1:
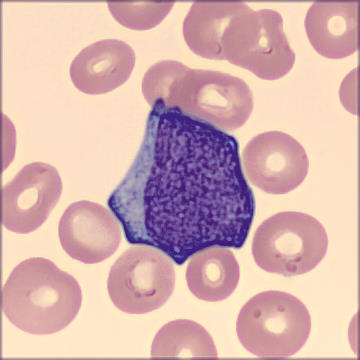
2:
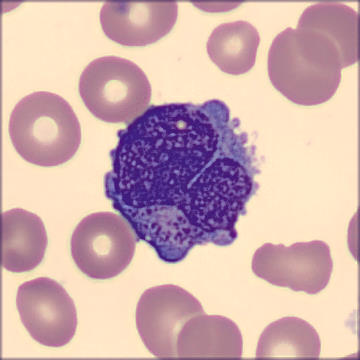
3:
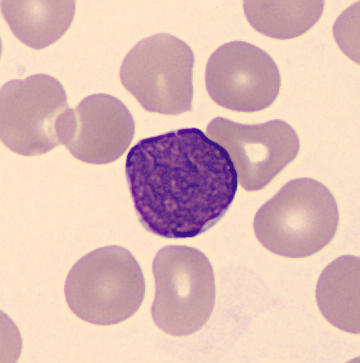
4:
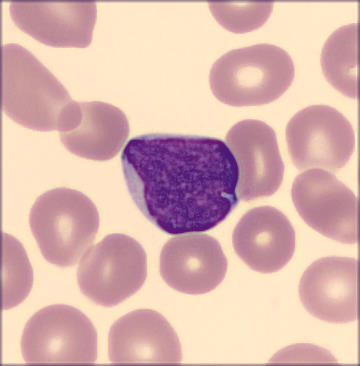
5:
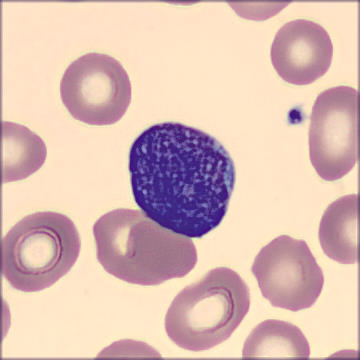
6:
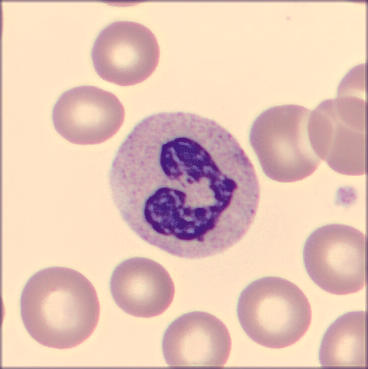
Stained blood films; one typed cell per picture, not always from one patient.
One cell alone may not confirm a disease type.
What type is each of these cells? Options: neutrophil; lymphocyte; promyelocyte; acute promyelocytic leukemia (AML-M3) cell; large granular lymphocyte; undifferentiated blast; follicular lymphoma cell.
1: undifferentiated blast
2: acute promyelocytic leukemia (AML-M3) cell
3: follicular lymphoma cell
4: follicular lymphoma cell
5: undifferentiated blast
6: neutrophil